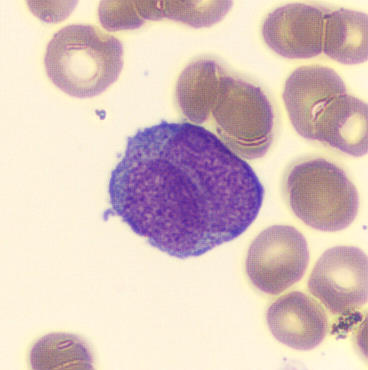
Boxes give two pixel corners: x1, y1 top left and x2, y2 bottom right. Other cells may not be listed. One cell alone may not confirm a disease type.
Blood smear, cell morphology.
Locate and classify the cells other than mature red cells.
Acute promyelocytic leukemia (AML-M3) cell: x1=103 y1=118 x2=267 y2=262